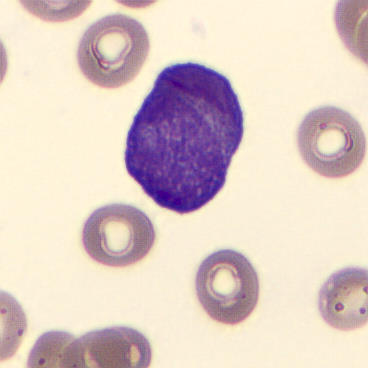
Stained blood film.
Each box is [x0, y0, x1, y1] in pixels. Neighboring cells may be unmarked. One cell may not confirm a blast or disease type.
Acute promyelocytic leukemia (AML-M3) cell: [123, 60, 248, 215]